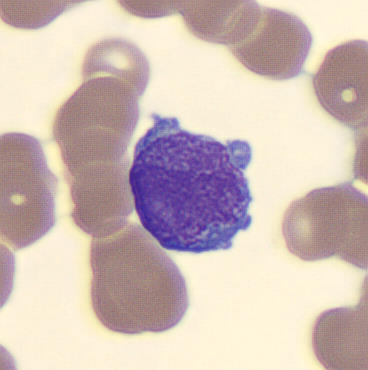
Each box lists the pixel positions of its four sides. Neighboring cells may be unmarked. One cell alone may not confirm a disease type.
Blood smear, cell morphology.
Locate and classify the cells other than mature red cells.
Undifferentiated blast: left=126, top=110, right=257, bottom=259